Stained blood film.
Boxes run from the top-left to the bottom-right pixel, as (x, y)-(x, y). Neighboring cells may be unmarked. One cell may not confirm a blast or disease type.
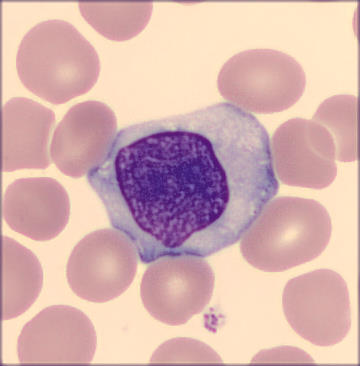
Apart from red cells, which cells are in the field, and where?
Hyperbasophilic/activated lymphocyte: (92, 103)-(277, 262)